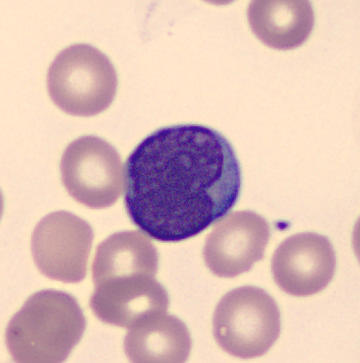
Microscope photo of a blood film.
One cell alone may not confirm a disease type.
Classified as a lymphocyte.